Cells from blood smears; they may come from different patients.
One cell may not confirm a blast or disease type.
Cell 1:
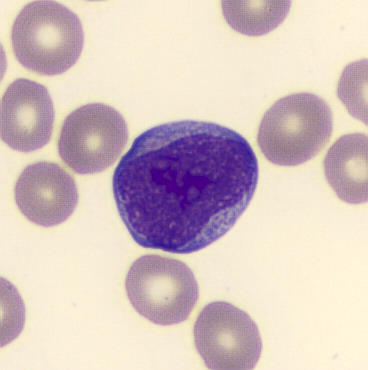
Undifferentiated blast.
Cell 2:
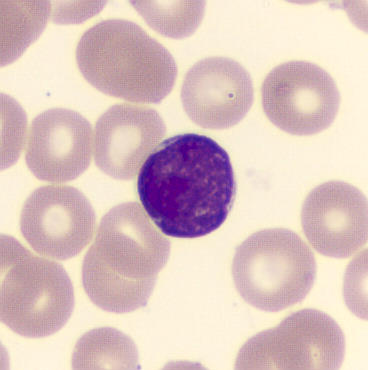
Follicular lymphoma cell.
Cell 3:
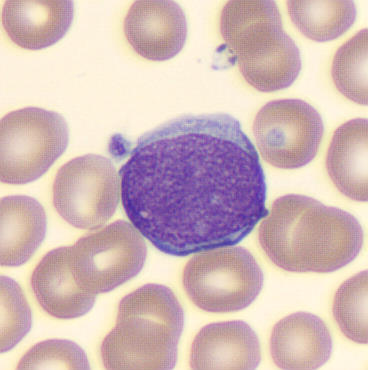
Mantle cell lymphoma cell.
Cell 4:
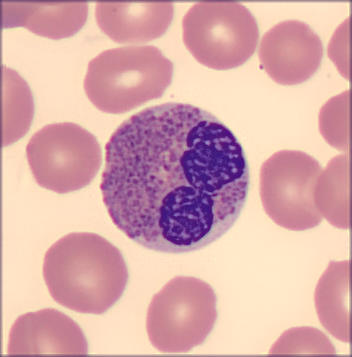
Eosinophil.